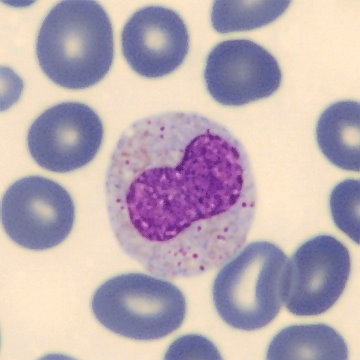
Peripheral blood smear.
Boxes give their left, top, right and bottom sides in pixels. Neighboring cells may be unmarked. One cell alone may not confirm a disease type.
Metamyelocyte: left=102, top=109, right=260, bottom=280